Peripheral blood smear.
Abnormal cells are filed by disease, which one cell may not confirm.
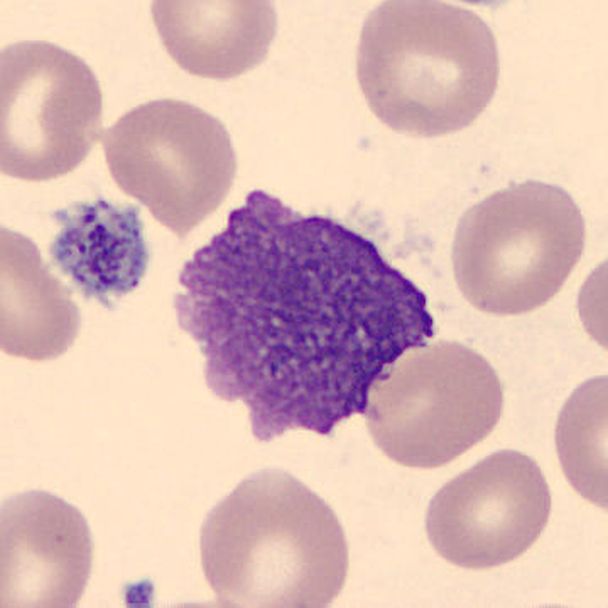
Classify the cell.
This is a lysed cell.